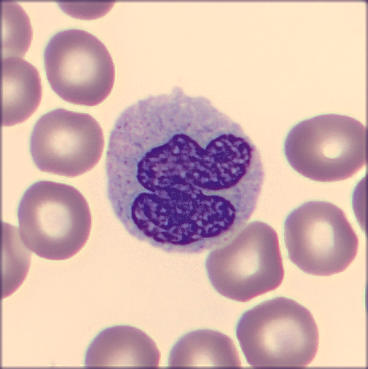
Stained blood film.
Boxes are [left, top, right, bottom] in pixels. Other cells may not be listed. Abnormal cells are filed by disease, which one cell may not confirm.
Monocyte: [102, 89, 263, 256]